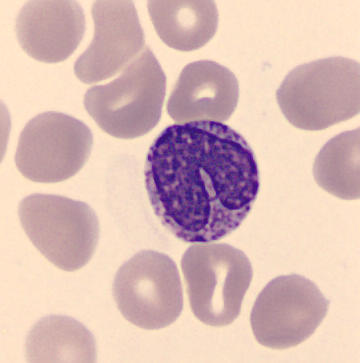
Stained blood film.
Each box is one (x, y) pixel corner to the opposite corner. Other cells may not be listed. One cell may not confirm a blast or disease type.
Metamyelocyte: (143, 117) to (261, 244)